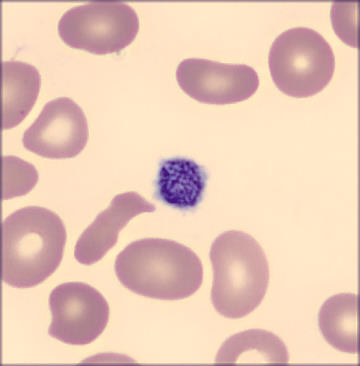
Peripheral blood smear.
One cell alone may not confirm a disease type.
Classified as a giant platelet.